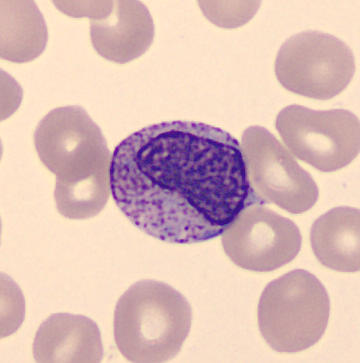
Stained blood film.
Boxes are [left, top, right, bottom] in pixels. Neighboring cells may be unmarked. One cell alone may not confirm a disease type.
Metamyelocyte: [107, 115, 252, 246]